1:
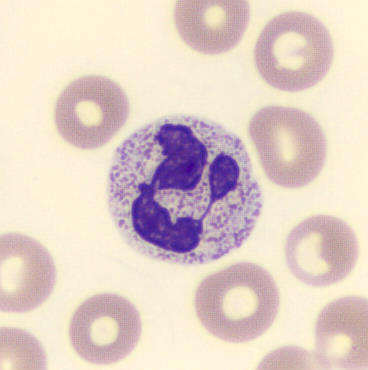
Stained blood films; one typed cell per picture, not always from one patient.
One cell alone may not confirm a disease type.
Neutrophil.
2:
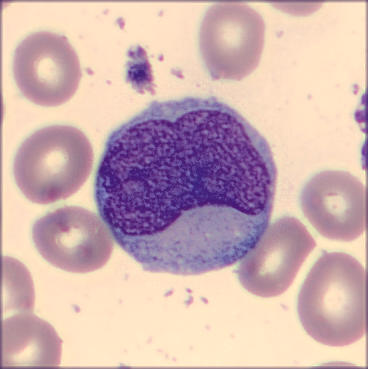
Monoblast.